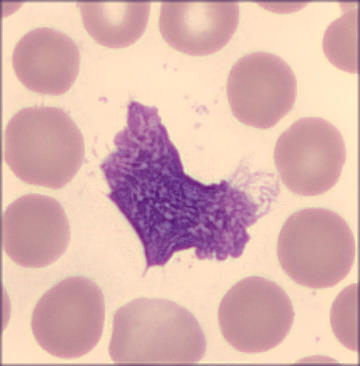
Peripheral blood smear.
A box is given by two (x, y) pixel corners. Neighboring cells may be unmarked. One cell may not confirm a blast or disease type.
Lysed cell: (103, 125)-(274, 263)